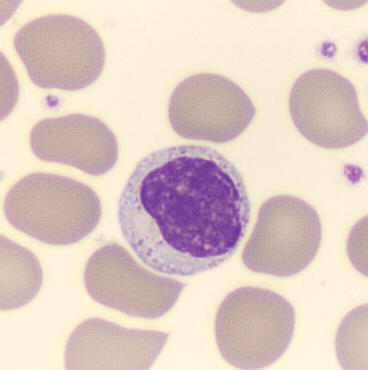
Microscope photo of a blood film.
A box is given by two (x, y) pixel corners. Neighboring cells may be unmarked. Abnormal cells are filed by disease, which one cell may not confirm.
Large granular lymphocyte: (114, 141)-(253, 279)